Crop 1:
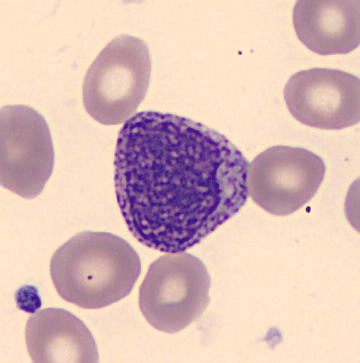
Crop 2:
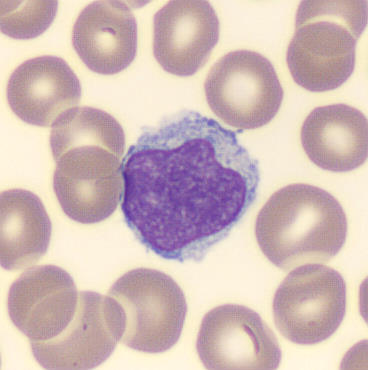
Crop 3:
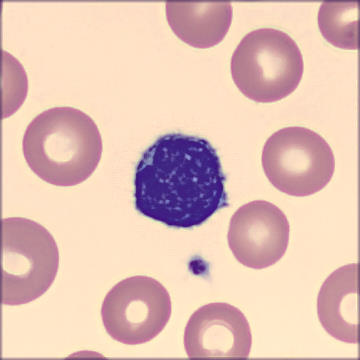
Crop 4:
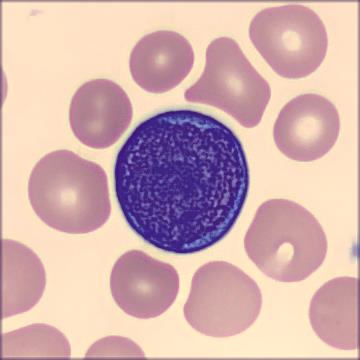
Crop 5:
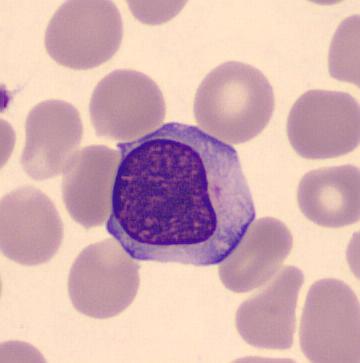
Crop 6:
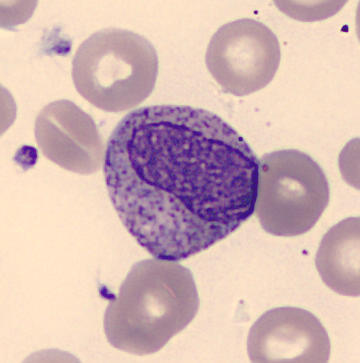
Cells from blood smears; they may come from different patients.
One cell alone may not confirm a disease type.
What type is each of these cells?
Crop 1: myelocyte
Crop 2: hyperbasophilic/activated lymphocyte
Crop 3: chronic lymphocytic leukemia cell
Crop 4: undifferentiated blast
Crop 5: hyperbasophilic/activated lymphocyte
Crop 6: myelocyte